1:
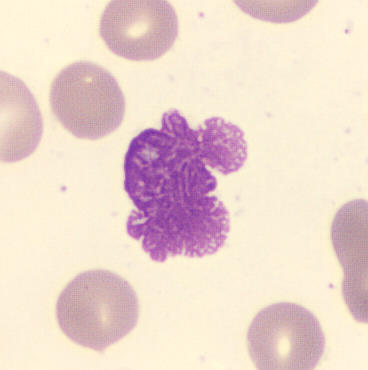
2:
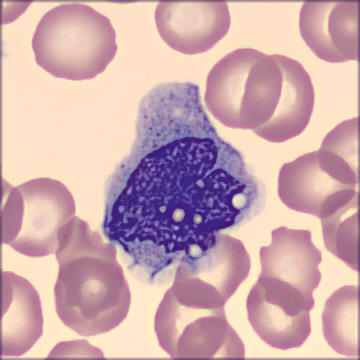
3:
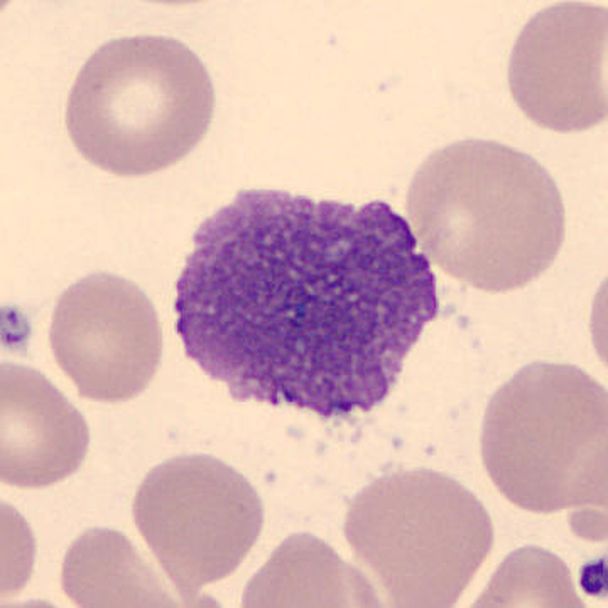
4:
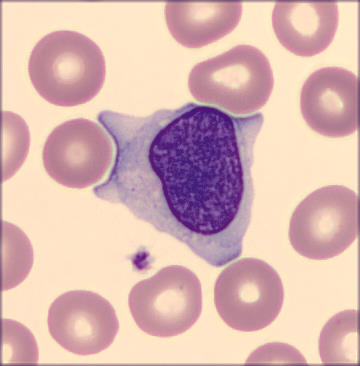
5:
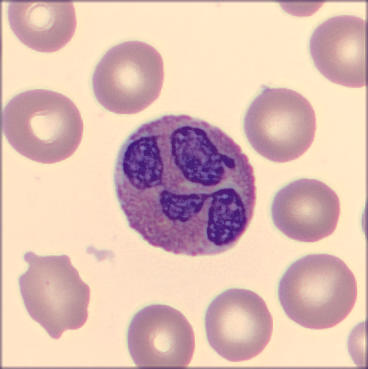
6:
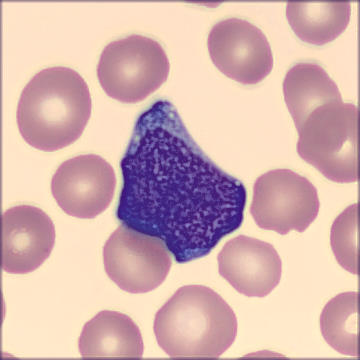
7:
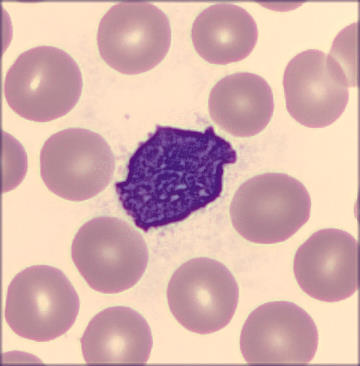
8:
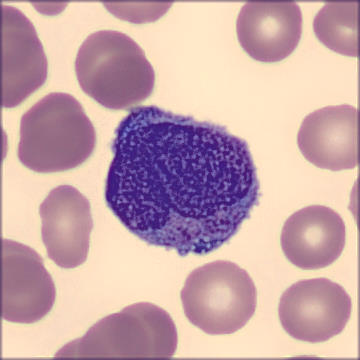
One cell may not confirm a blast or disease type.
Separate pictures from peripheral blood smears.
1: lysed cell
2: monocyte
3: lysed cell
4: hyperbasophilic/activated lymphocyte
5: eosinophil
6: lymphoblast
7: lysed cell
8: acute promyelocytic leukemia (AML-M3) cell